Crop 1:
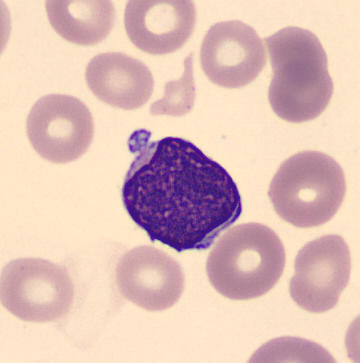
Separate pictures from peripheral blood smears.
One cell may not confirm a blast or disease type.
Lymphocyte.
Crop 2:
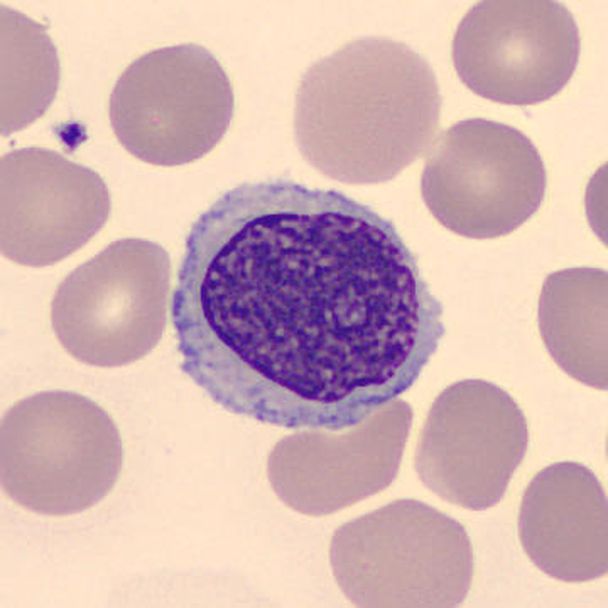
Marginal zone lymphoma cell.
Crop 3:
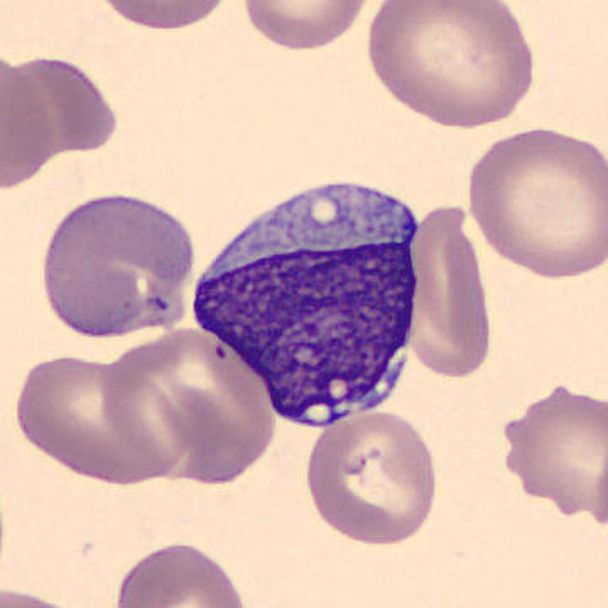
Monocyte.
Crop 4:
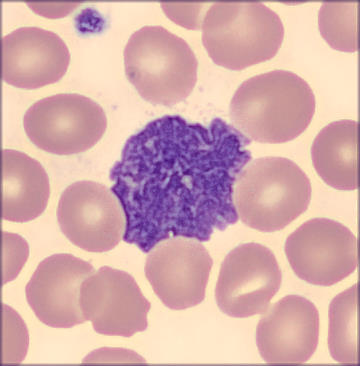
Lysed cell.